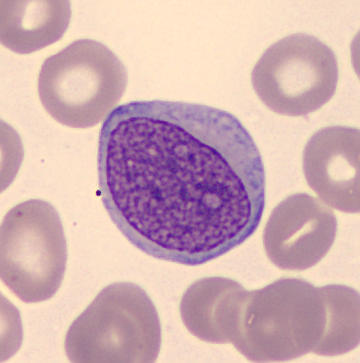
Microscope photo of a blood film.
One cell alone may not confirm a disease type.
The cell is a mantle cell lymphoma cell.